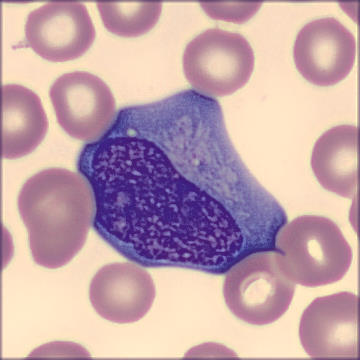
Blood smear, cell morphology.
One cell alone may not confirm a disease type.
Hyperbasophilic/activated lymphocyte.